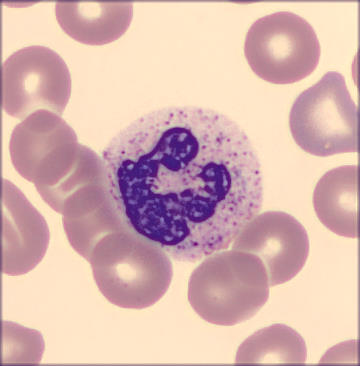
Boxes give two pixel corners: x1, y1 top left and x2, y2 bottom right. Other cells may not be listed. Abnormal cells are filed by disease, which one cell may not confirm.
Stained blood film.
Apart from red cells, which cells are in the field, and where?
Neutrophil: x1=101 y1=104 x2=263 y2=263